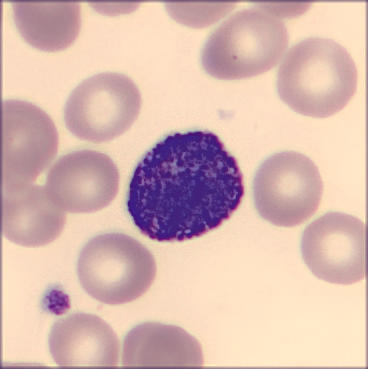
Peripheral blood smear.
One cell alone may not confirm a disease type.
This is a basophil.